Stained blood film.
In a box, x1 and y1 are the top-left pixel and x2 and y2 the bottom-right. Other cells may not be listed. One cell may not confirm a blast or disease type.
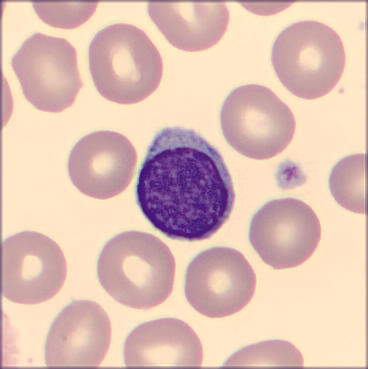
x1=134 y1=125 x2=234 y2=241: chronic lymphocytic leukemia cell